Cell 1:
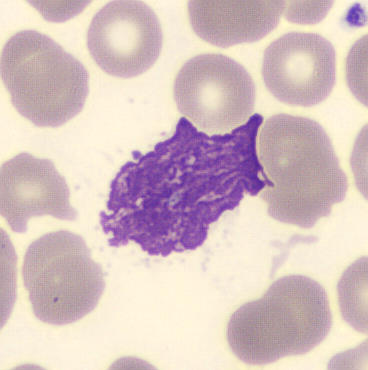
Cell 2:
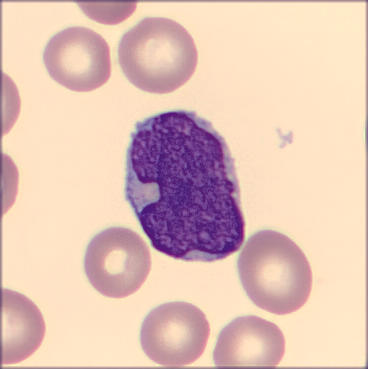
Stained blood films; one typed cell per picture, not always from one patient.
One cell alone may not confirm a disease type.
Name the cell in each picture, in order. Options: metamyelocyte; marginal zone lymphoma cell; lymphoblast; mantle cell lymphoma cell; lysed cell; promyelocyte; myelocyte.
Cell 1: lysed cell
Cell 2: lymphoblast